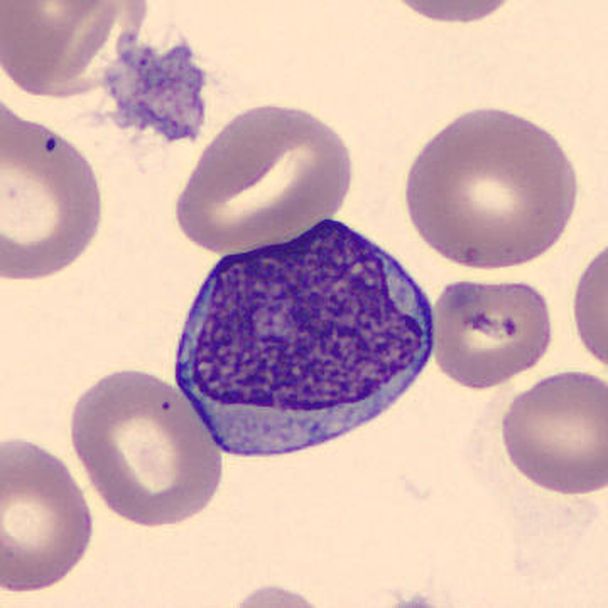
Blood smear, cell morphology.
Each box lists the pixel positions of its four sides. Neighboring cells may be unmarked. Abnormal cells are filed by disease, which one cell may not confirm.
left=173, top=217, right=434, bottom=460: myeloblast